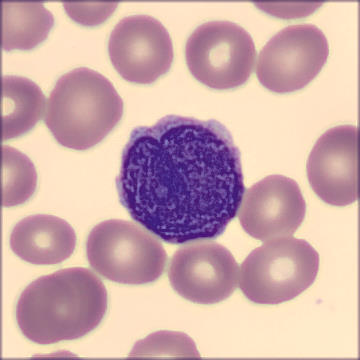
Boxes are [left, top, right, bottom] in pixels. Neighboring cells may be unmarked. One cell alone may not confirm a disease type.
Peripheral blood smear.
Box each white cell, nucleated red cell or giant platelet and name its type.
Acute promyelocytic leukemia (AML-M3) cell: [115, 112, 247, 244]